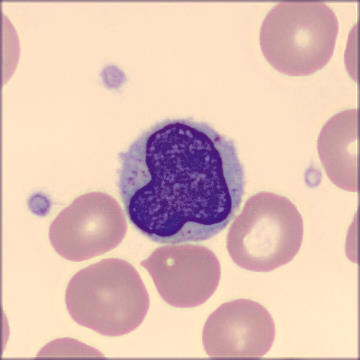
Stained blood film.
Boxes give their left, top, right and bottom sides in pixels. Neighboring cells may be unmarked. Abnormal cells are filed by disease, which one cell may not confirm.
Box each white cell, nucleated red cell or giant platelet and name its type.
Large granular lymphocyte: left=117, top=117, right=246, bottom=246